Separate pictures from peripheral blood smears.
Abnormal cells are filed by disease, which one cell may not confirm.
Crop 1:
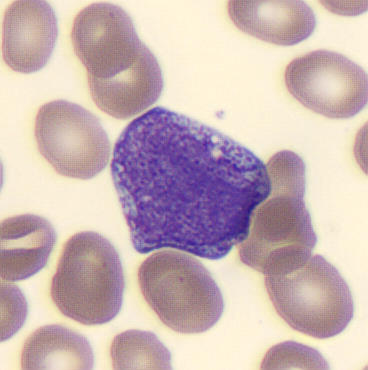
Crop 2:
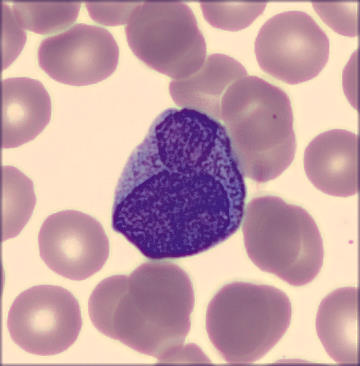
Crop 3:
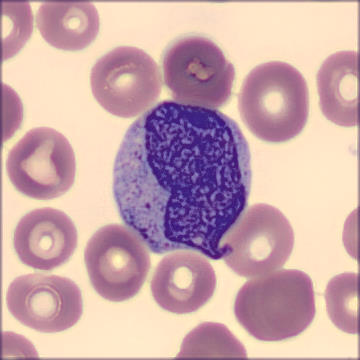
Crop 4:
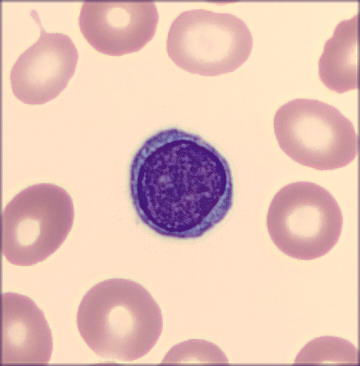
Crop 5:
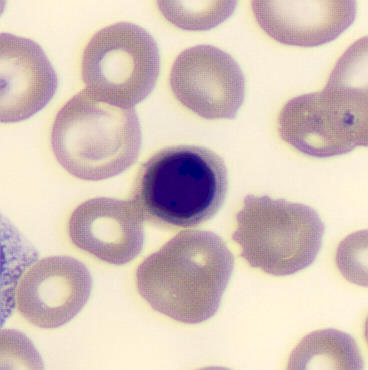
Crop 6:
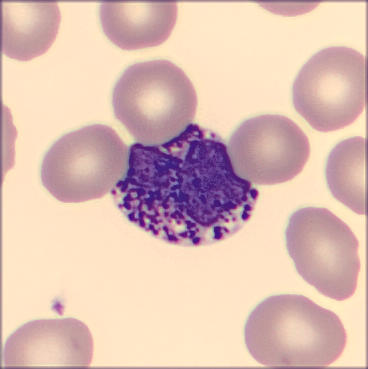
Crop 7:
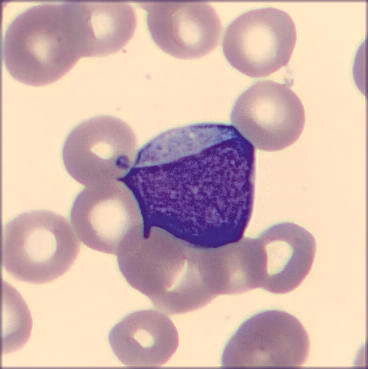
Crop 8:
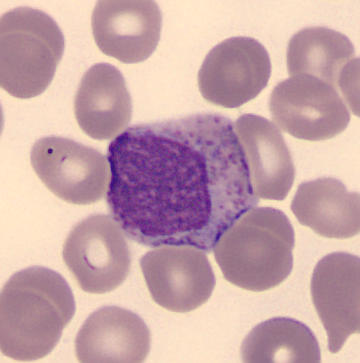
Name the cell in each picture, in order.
Crop 1: myeloblast
Crop 2: acute promyelocytic leukemia (AML-M3) cell
Crop 3: acute promyelocytic leukemia (AML-M3) cell
Crop 4: lymphocyte
Crop 5: erythroblast
Crop 6: basophil
Crop 7: undifferentiated blast
Crop 8: myelocyte